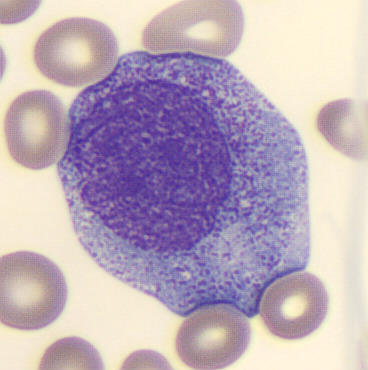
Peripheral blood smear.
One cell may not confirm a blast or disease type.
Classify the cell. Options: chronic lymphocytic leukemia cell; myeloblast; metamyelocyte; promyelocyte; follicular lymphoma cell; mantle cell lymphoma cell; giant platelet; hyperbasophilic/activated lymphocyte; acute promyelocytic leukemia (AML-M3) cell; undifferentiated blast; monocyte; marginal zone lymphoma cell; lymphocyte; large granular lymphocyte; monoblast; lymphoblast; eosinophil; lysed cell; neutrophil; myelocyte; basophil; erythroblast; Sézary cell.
This is a promyelocyte.